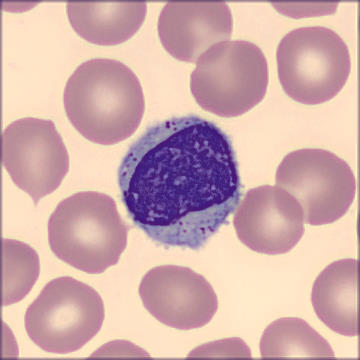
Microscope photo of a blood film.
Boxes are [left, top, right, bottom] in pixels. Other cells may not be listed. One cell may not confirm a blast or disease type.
[116, 113, 244, 252]: large granular lymphocyte